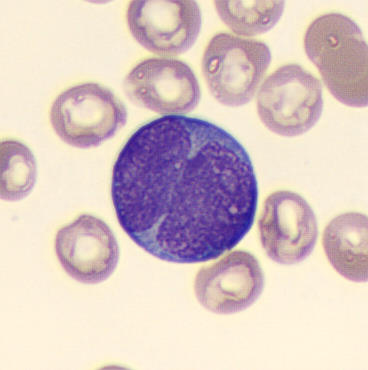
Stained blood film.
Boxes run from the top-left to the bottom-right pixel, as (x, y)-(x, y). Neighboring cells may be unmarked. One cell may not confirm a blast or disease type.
(106, 109)-(265, 268): acute promyelocytic leukemia (AML-M3) cell